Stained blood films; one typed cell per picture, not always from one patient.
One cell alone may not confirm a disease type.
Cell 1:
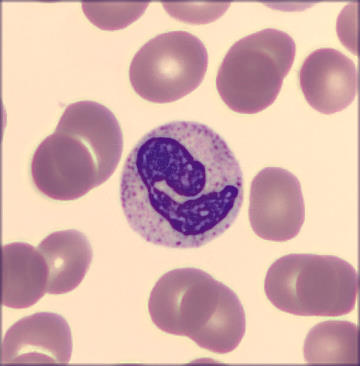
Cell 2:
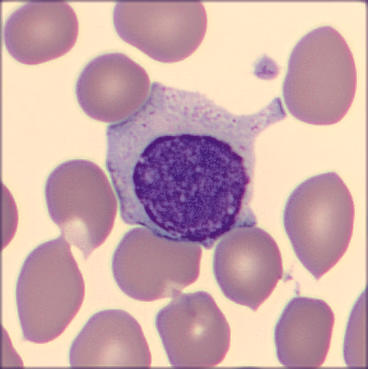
Cell 1: neutrophil
Cell 2: large granular lymphocyte